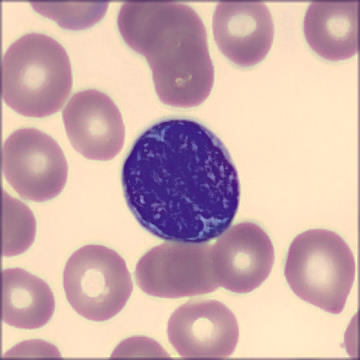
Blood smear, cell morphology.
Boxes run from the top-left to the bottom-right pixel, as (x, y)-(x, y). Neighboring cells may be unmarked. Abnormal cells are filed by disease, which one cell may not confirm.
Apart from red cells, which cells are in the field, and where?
Undifferentiated blast: (119, 115)-(243, 244)